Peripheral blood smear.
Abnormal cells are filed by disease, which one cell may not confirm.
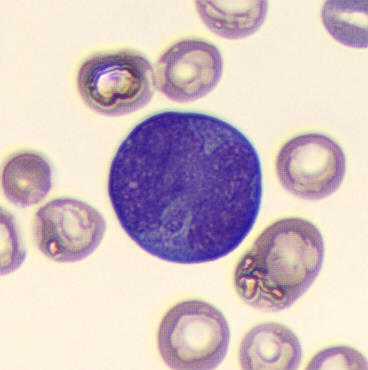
This is an acute promyelocytic leukemia (AML-M3) cell.